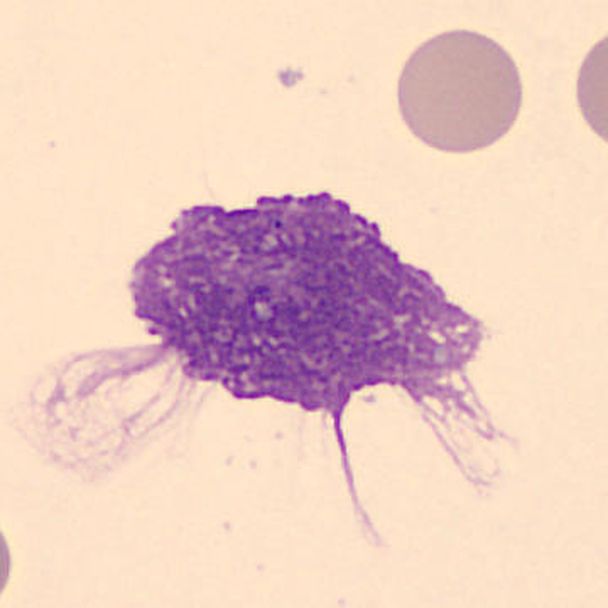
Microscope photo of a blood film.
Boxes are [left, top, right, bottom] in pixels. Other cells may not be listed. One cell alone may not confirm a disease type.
Lysed cell: [134, 185, 478, 414]